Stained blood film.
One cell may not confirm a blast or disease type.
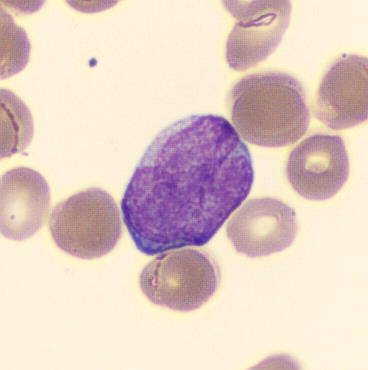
The cell is an acute promyelocytic leukemia (AML-M3) cell.